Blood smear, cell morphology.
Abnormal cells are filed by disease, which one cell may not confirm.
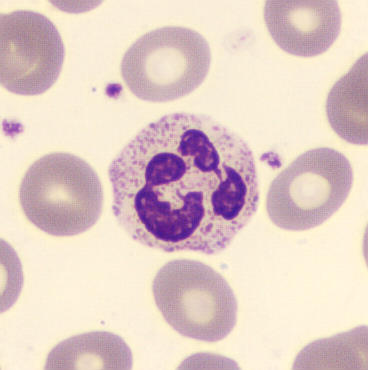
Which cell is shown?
Neutrophil.